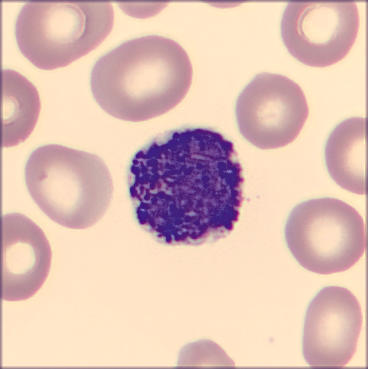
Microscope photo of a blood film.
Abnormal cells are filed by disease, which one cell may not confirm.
Basophil.